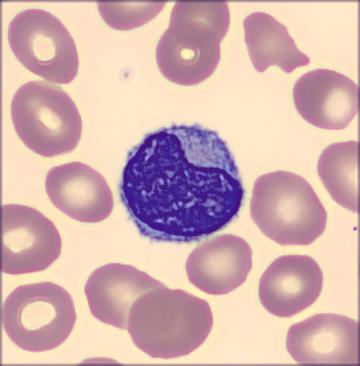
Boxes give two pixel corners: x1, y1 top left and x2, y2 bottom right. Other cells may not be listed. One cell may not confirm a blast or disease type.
Stained blood film.
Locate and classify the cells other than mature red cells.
Lymphocyte: x1=117 y1=120 x2=245 y2=246